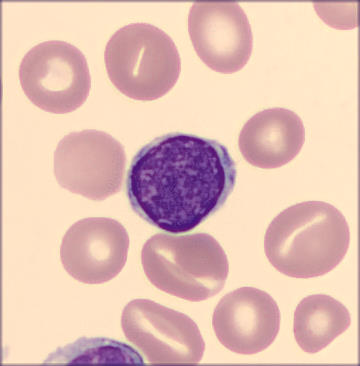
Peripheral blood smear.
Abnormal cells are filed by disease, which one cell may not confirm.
This is a chronic lymphocytic leukemia cell.